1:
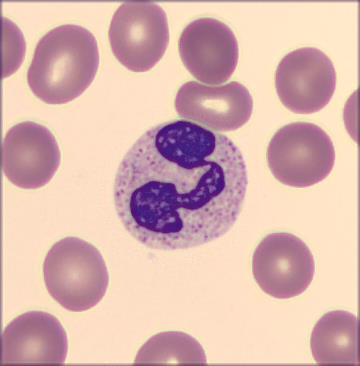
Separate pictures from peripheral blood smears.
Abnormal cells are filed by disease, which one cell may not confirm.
Neutrophil.
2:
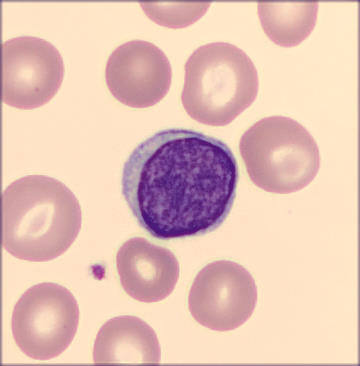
Chronic lymphocytic leukemia cell.
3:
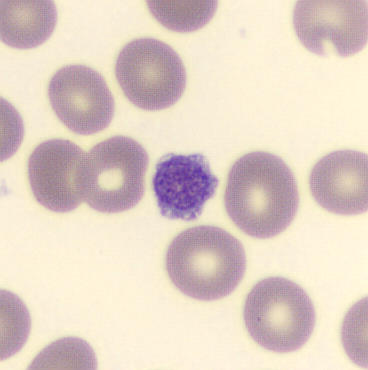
Giant platelet.